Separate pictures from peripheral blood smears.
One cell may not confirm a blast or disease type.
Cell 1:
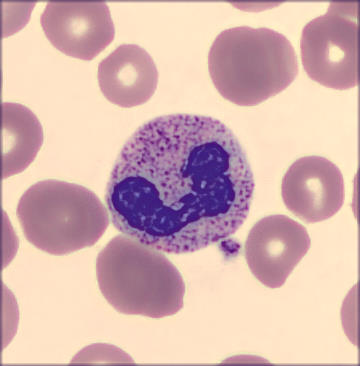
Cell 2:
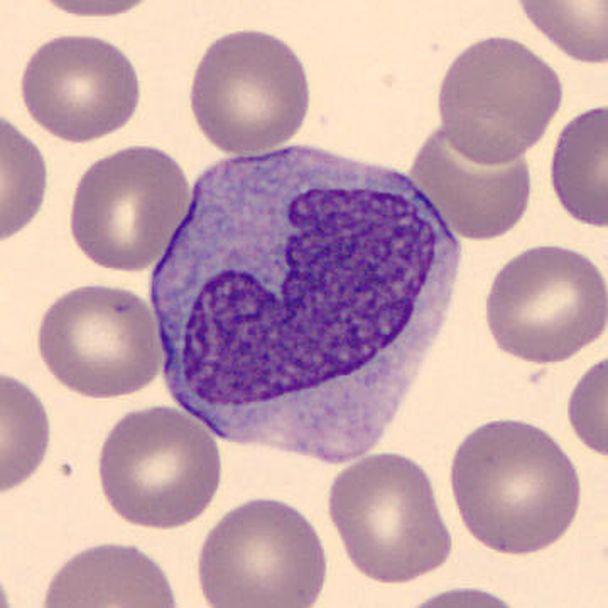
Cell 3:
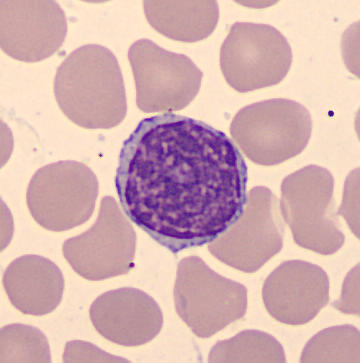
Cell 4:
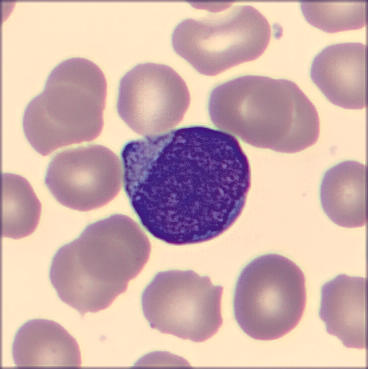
Cell 1: neutrophil
Cell 2: monocyte
Cell 3: mantle cell lymphoma cell
Cell 4: undifferentiated blast